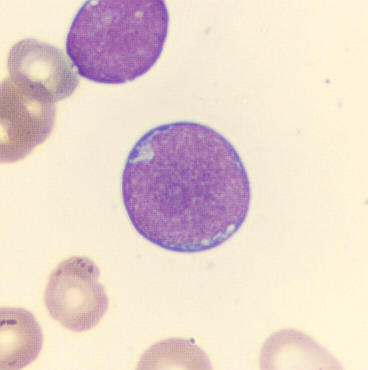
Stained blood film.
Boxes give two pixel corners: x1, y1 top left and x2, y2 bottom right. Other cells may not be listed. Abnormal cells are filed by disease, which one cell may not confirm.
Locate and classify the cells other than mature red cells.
Lymphoblast: x1=64 y1=0 x2=173 y2=86
Lymphoblast: x1=119 y1=117 x2=255 y2=257